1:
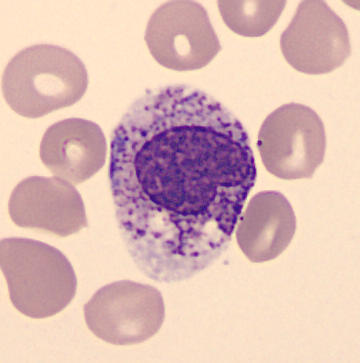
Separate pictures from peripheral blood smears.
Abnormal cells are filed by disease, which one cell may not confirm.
Metamyelocyte.
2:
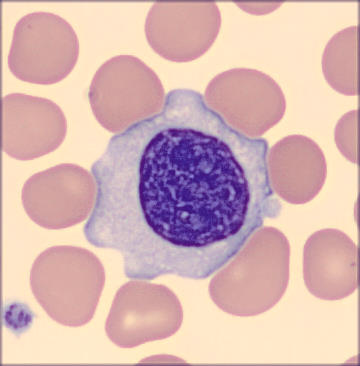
Marginal zone lymphoma cell.